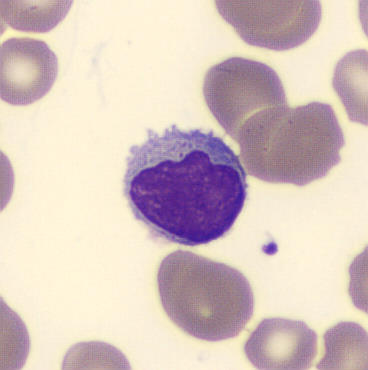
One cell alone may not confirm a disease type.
Blood smear, cell morphology.
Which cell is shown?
This is a lymphocyte.